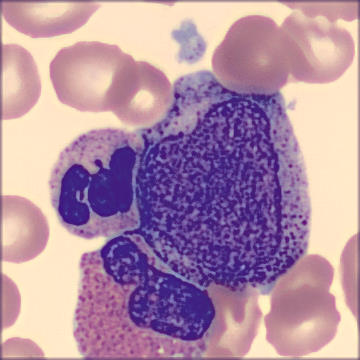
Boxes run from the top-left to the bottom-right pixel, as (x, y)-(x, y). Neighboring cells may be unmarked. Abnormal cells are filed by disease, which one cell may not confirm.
Blood smear, cell morphology.
(133, 64)-(312, 304): promyelocyte